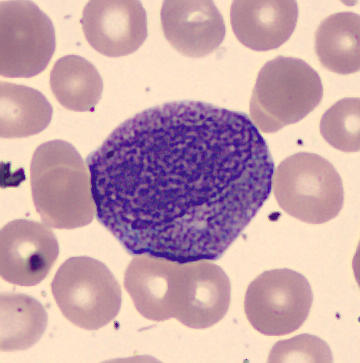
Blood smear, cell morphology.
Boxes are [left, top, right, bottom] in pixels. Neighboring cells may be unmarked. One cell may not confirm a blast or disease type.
[84, 96, 271, 265]: promyelocyte